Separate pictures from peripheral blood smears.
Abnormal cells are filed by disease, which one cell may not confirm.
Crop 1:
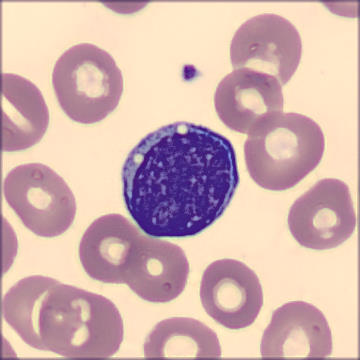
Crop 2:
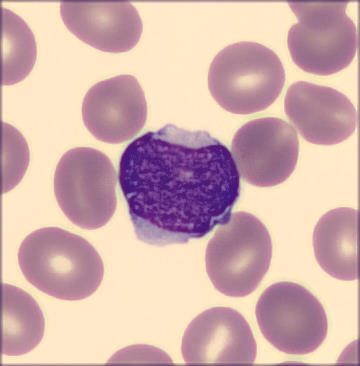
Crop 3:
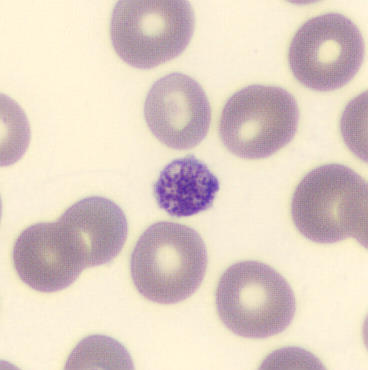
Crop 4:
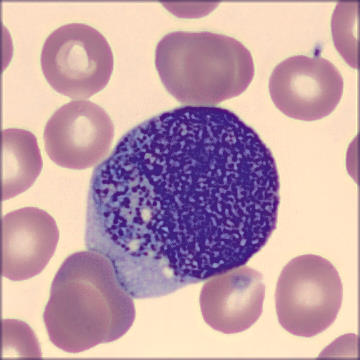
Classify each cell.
Crop 1: lymphocyte
Crop 2: follicular lymphoma cell
Crop 3: giant platelet
Crop 4: promyelocyte